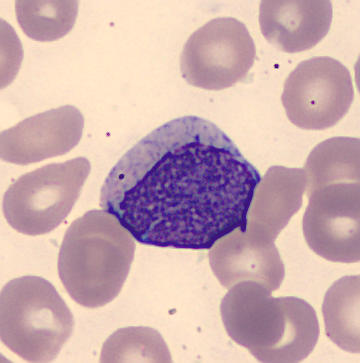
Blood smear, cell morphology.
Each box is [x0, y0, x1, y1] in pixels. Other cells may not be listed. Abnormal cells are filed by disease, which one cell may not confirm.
Myeloblast: [99, 115, 259, 251]